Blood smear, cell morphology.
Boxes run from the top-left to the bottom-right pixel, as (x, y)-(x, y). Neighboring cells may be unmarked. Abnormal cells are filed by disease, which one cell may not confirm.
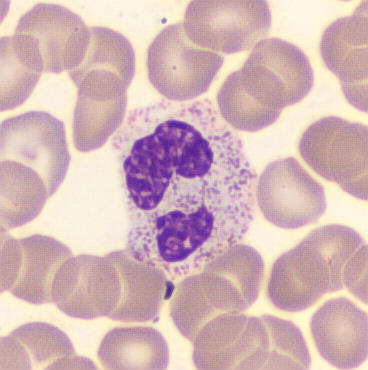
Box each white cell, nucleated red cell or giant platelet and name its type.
Neutrophil: (111, 95)-(259, 277)